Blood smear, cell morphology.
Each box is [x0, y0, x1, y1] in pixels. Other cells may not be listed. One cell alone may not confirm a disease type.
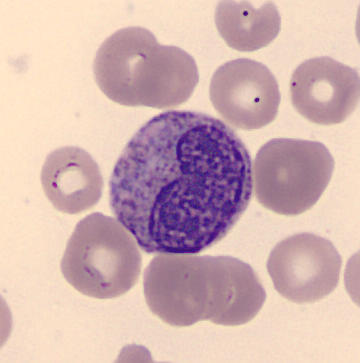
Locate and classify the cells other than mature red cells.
Metamyelocyte: [107, 106, 255, 254]